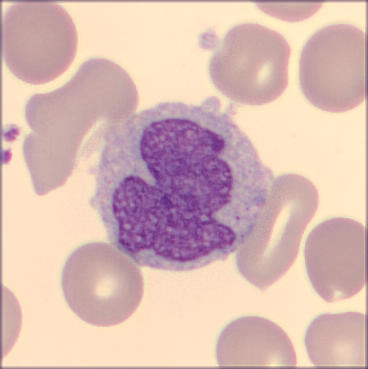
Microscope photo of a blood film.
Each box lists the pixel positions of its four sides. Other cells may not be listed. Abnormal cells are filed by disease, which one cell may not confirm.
Monocyte: left=92, top=98, right=269, bottom=274